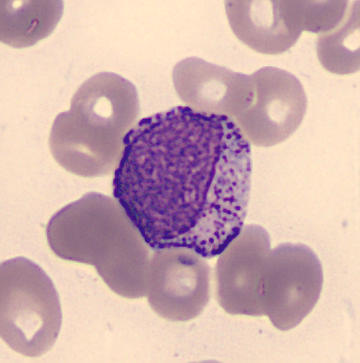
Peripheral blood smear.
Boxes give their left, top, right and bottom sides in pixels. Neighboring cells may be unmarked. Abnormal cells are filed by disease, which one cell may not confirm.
left=111, top=102, right=252, bottom=259: myelocyte